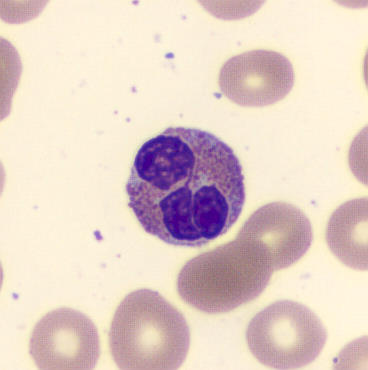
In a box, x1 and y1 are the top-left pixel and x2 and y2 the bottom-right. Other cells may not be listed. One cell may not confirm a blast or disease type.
Stained blood film.
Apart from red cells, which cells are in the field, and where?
Eosinophil: x1=124 y1=123 x2=248 y2=250